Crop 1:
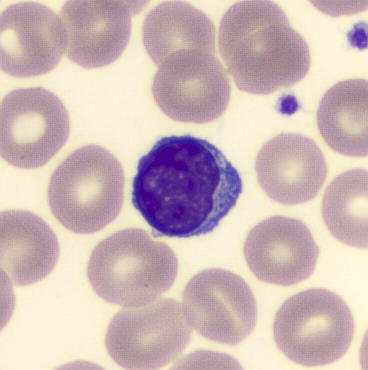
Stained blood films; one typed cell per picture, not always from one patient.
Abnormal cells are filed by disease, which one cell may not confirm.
Hyperbasophilic/activated lymphocyte.
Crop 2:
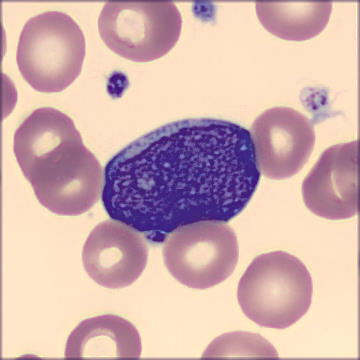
Myeloblast.